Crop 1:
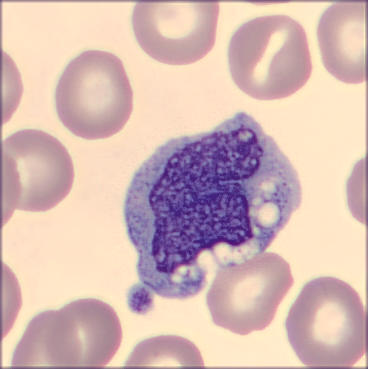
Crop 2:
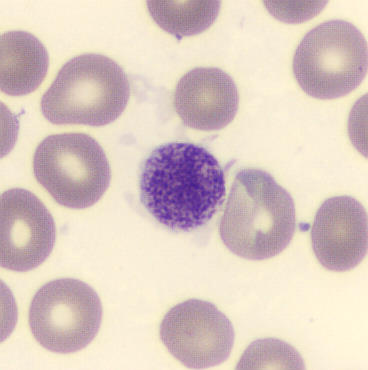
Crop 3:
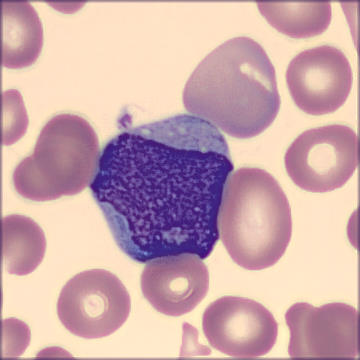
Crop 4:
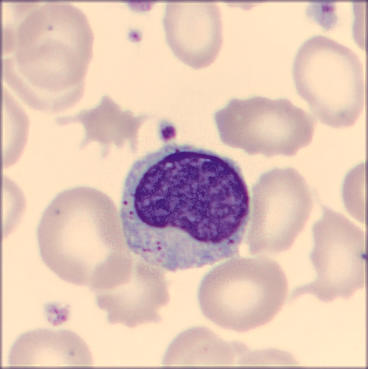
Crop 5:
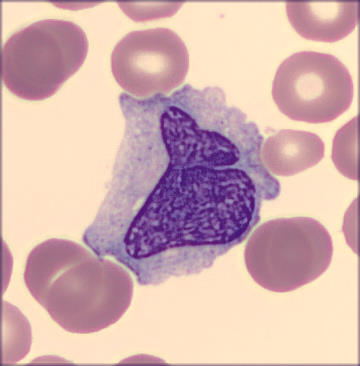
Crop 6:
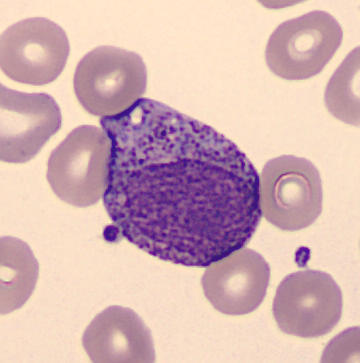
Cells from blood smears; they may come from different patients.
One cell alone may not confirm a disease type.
Crop 1: monocyte
Crop 2: giant platelet
Crop 3: undifferentiated blast
Crop 4: large granular lymphocyte
Crop 5: monocyte
Crop 6: promyelocyte